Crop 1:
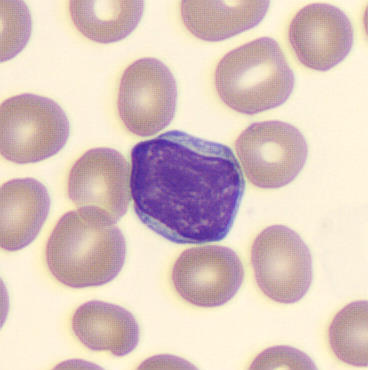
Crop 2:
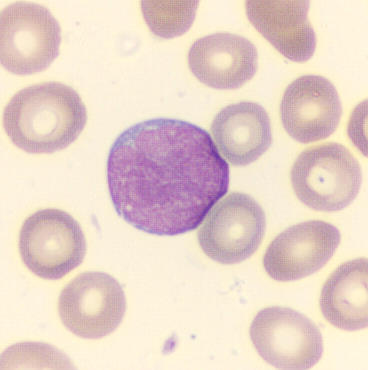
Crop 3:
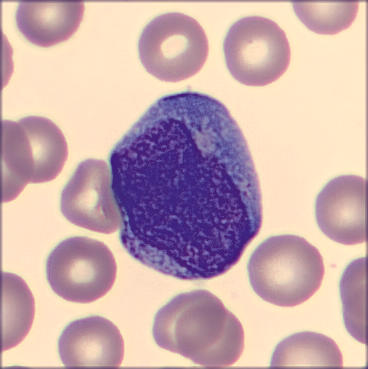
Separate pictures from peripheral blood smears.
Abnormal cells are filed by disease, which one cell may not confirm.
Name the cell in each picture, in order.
Crop 1: chronic lymphocytic leukemia cell
Crop 2: lymphoblast
Crop 3: monoblast